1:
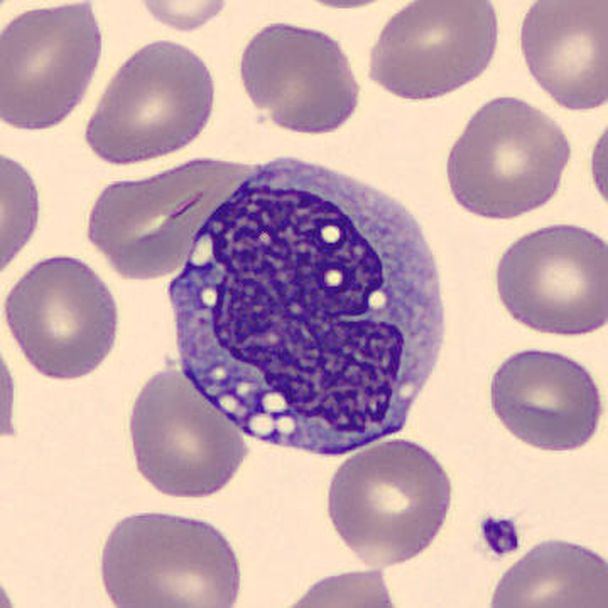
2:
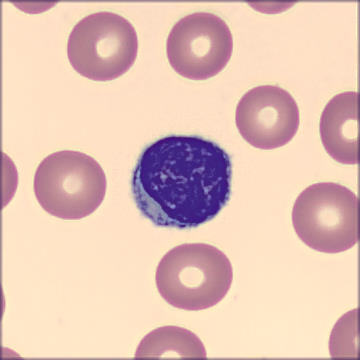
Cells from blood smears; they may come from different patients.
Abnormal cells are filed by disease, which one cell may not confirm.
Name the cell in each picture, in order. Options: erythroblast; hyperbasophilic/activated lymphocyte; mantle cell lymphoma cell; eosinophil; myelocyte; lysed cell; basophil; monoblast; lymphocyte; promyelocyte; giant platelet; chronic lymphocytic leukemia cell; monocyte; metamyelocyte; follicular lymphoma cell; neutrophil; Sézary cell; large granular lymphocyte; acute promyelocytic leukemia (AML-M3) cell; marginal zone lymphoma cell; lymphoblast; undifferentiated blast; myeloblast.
1: monocyte
2: chronic lymphocytic leukemia cell